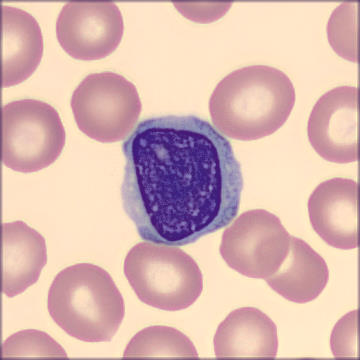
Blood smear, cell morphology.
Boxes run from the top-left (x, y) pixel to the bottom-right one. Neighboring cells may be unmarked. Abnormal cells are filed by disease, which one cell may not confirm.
(120, 111) to (244, 246): chronic lymphocytic leukemia cell